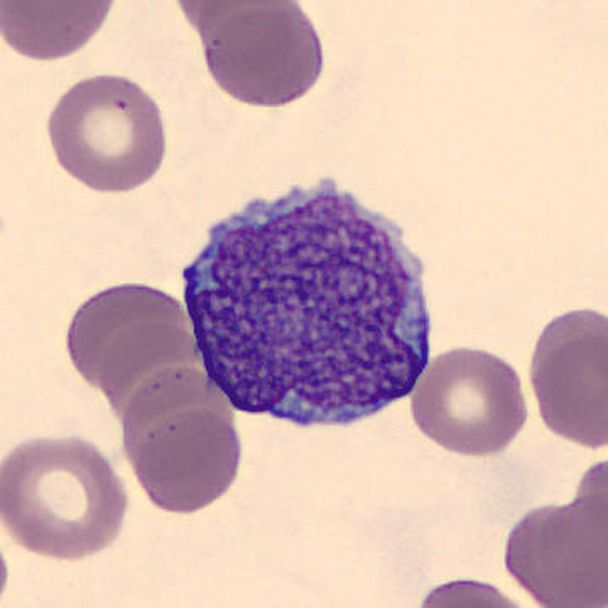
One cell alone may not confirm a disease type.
Peripheral blood smear.
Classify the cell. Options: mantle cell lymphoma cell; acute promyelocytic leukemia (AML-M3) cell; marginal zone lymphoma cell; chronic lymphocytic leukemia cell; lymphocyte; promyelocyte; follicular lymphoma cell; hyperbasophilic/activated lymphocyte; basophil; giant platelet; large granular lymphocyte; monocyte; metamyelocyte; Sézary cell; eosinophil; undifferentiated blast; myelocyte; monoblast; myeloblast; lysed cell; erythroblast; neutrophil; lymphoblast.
Myeloblast.